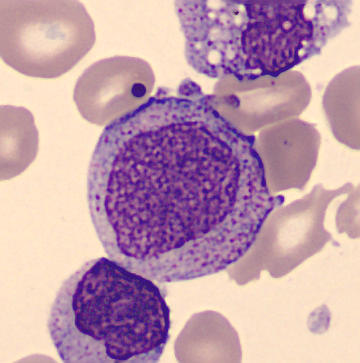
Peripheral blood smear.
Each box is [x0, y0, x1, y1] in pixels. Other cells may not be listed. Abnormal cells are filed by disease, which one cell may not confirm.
[85, 85, 269, 287]: myelocyte